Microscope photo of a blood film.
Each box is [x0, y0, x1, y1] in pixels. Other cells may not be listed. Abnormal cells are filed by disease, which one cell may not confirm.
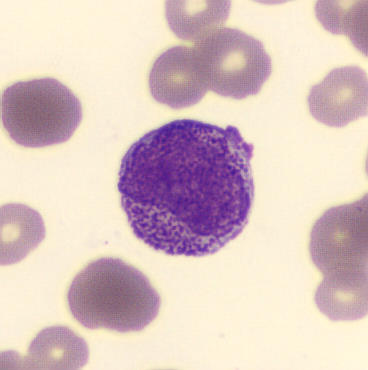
Acute promyelocytic leukemia (AML-M3) cell: [114, 116, 259, 261]